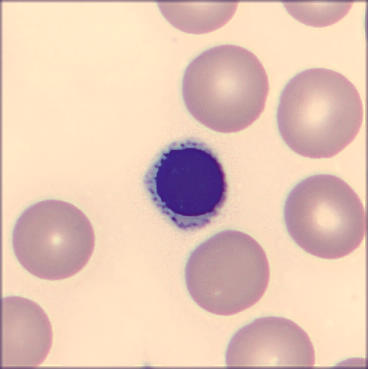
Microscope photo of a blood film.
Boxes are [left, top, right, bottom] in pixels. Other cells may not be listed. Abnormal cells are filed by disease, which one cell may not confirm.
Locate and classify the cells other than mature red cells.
Erythroblast: [143, 136, 227, 231]